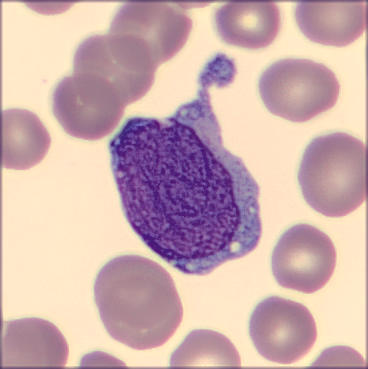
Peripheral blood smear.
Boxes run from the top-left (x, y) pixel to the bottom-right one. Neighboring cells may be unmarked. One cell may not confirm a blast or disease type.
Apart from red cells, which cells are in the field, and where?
Myeloblast: (106, 93) to (263, 276)